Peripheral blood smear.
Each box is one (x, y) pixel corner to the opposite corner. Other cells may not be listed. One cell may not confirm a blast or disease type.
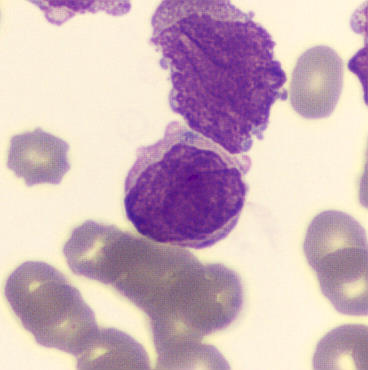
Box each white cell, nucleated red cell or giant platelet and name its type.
Acute promyelocytic leukemia (AML-M3) cell: (122, 122) to (253, 252)
Acute promyelocytic leukemia (AML-M3) cell: (148, 1) to (286, 153)